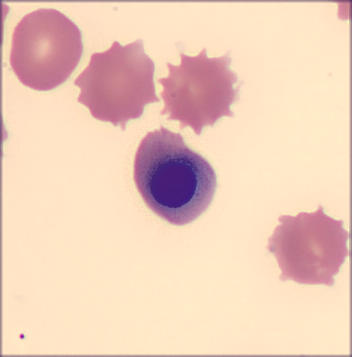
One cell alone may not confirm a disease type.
Stained blood film.
Classified as an erythroblast.